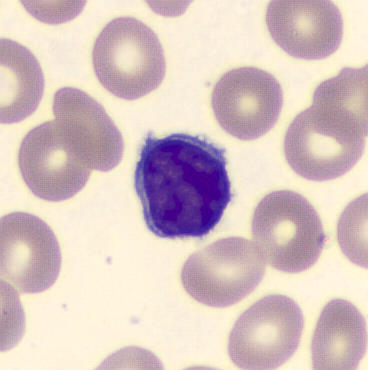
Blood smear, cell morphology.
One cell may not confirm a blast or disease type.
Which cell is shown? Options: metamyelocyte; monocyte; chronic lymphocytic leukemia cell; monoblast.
Chronic lymphocytic leukemia cell.